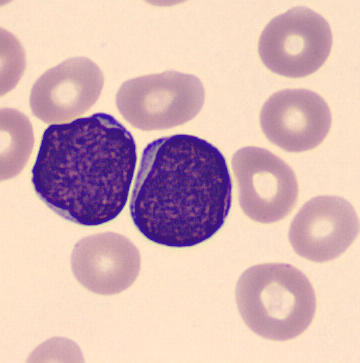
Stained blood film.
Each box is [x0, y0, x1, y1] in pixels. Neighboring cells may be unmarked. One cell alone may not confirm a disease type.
[30, 111, 137, 227]: lymphocyte
[129, 132, 234, 248]: lymphocyte